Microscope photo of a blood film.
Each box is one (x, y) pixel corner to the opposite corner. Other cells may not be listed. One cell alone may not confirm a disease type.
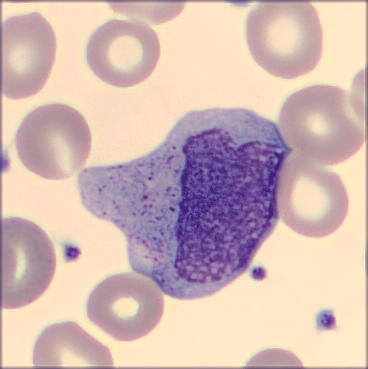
(77, 105) to (289, 300): monocyte